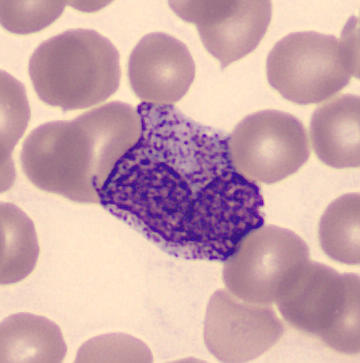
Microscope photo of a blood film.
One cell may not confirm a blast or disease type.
Metamyelocyte.